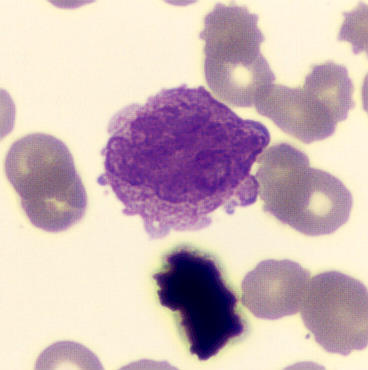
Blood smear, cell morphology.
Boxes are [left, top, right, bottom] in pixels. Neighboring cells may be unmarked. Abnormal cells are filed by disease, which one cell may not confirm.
Acute promyelocytic leukemia (AML-M3) cell: [98, 82, 268, 239]